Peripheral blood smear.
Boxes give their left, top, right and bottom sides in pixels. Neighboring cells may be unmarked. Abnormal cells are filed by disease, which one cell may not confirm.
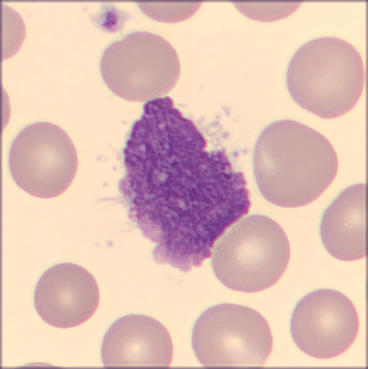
Lysed cell: left=117, top=94, right=249, bottom=271